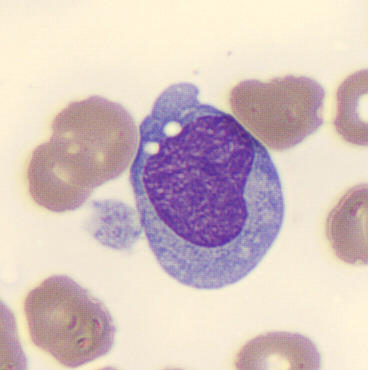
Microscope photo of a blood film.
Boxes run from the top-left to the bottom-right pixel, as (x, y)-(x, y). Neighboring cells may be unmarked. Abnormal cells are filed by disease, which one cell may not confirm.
(127, 82)-(287, 293): monoblast